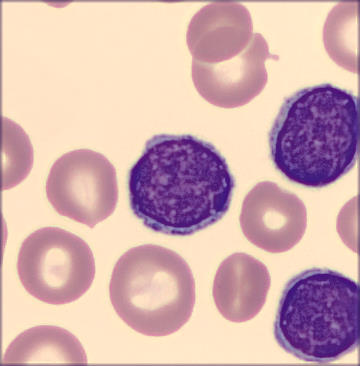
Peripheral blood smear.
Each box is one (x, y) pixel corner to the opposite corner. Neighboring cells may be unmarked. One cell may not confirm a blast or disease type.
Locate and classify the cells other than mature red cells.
3 cells are marked: chronic lymphocytic leukemia cell (3).
Chronic lymphocytic leukemia cell: (125, 132) to (236, 238)
Chronic lymphocytic leukemia cell: (266, 83) to (358, 187)
Chronic lymphocytic leukemia cell: (272, 265) to (358, 363)